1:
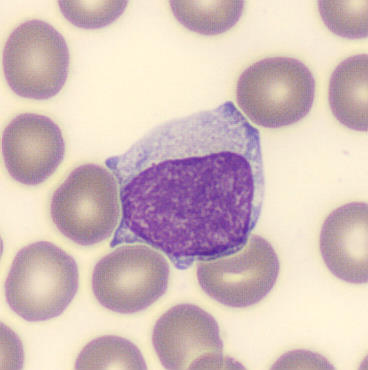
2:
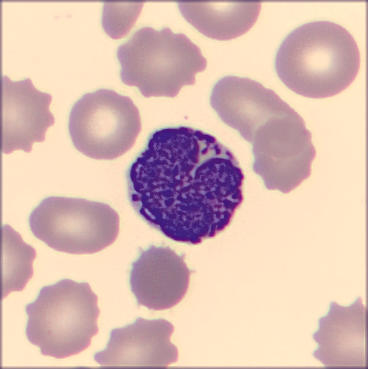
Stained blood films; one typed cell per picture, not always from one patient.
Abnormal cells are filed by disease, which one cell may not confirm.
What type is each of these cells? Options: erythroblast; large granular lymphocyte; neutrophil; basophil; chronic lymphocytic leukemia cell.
1: large granular lymphocyte
2: basophil